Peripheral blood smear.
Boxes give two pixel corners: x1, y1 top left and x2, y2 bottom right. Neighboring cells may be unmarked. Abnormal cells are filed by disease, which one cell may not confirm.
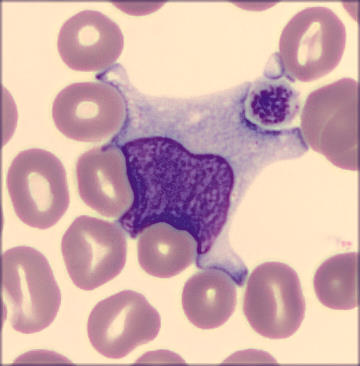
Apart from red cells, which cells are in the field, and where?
Hyperbasophilic/activated lymphocyte: x1=82 y1=78 x2=260 y2=270